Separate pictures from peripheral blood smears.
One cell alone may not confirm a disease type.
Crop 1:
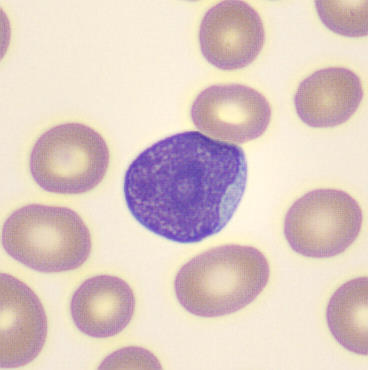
Undifferentiated blast.
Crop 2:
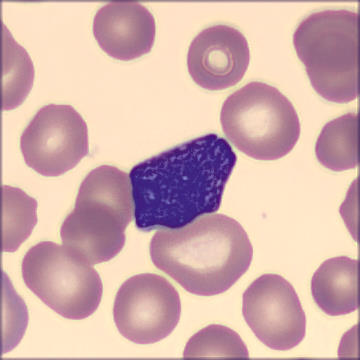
Lymphoblast.